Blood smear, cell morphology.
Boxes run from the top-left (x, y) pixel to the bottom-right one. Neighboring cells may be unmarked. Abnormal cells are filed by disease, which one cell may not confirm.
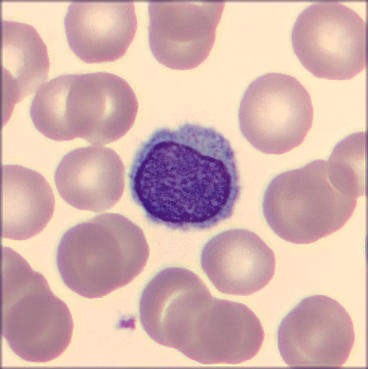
Lymphocyte: (128, 120) to (241, 231)